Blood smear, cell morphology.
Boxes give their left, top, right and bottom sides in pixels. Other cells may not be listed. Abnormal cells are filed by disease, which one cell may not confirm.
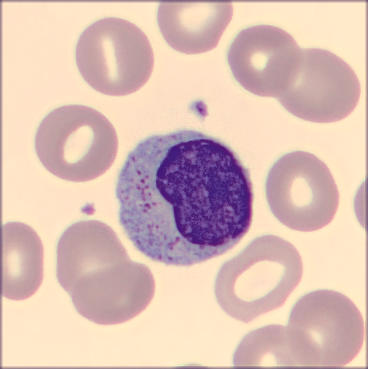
Large granular lymphocyte: left=112, top=126, right=253, bottom=267